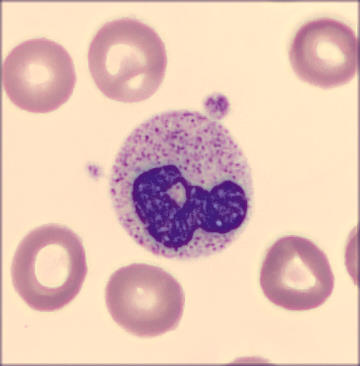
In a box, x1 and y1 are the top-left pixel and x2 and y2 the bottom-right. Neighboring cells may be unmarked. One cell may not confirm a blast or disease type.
Stained blood film.
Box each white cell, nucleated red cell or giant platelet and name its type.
Neutrophil: x1=108 y1=109 x2=253 y2=263